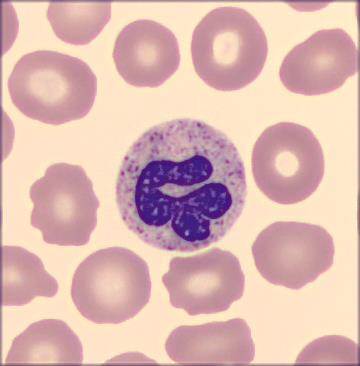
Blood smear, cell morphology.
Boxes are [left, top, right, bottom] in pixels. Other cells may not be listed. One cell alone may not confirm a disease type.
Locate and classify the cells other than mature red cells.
Neutrophil: [113, 117, 249, 255]